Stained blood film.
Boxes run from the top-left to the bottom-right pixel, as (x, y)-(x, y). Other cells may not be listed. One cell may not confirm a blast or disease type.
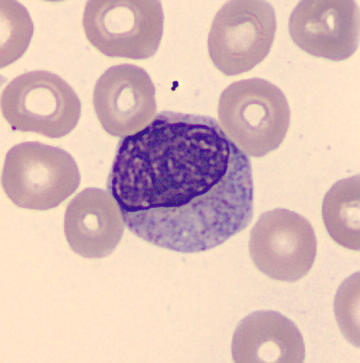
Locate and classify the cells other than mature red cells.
Myelocyte: (105, 107)-(254, 253)